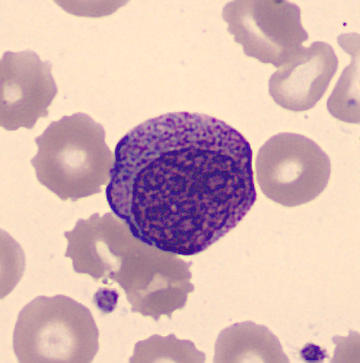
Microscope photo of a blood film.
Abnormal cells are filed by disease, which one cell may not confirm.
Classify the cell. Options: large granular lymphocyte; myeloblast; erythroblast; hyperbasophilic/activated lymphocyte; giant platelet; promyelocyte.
Promyelocyte.